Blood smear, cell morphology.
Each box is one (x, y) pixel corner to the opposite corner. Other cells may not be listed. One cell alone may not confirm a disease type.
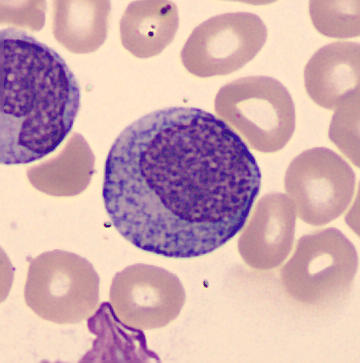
(99, 105) to (262, 258): myelocyte